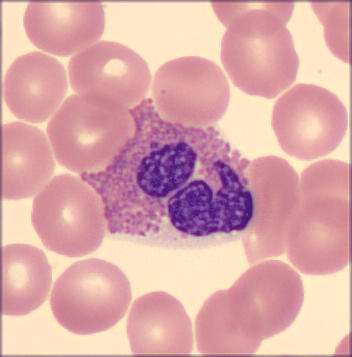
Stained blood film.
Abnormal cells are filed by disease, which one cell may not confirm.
Classified as an eosinophil.